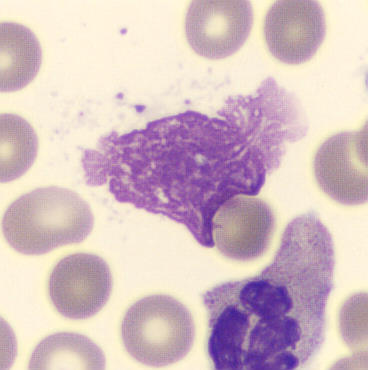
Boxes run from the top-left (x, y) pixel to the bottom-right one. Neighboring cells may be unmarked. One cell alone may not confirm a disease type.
Stained blood film.
(72, 93) to (312, 251): lysed cell